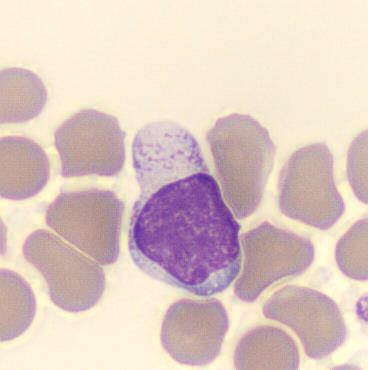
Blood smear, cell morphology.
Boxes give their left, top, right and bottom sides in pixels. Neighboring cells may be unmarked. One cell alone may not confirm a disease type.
Large granular lymphocyte: left=126, top=169, right=243, bottom=298